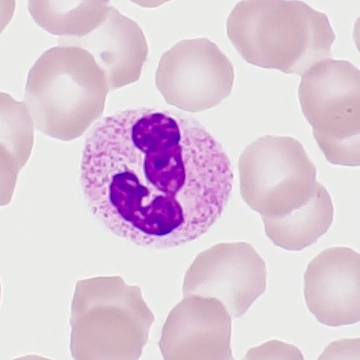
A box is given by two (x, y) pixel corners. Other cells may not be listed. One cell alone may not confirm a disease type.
Stained blood film.
Neutrophil: (77, 102)-(234, 252)